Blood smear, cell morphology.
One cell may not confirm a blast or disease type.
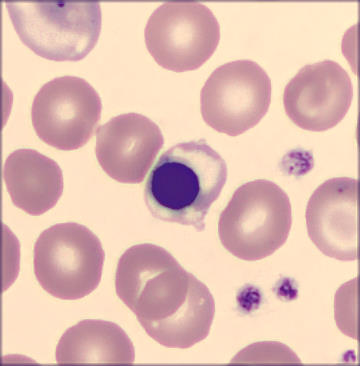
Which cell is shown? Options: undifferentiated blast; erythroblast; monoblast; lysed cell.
Erythroblast.